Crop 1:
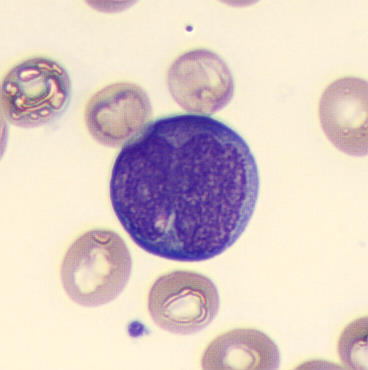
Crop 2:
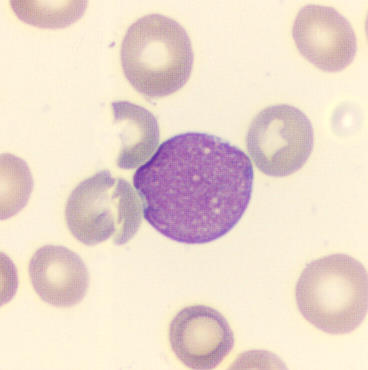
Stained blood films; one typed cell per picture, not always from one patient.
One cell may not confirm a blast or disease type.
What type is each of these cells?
Crop 1: acute promyelocytic leukemia (AML-M3) cell
Crop 2: lymphoblast